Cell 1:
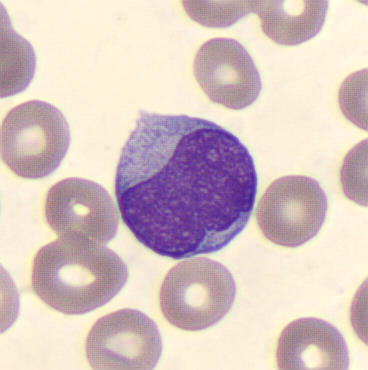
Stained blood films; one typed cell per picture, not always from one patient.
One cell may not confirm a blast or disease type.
Myeloblast.
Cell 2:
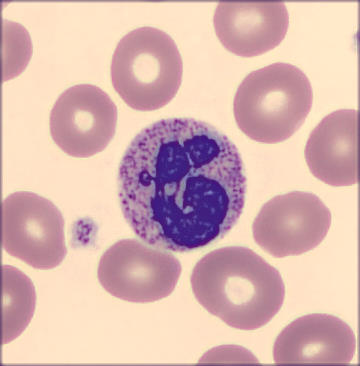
Neutrophil.
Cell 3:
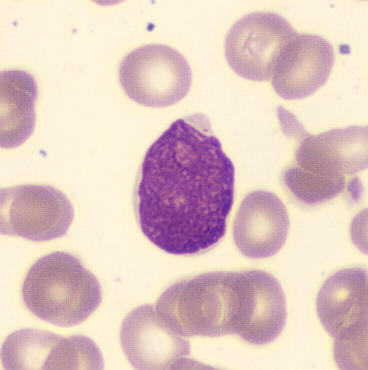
Lymphoblast.
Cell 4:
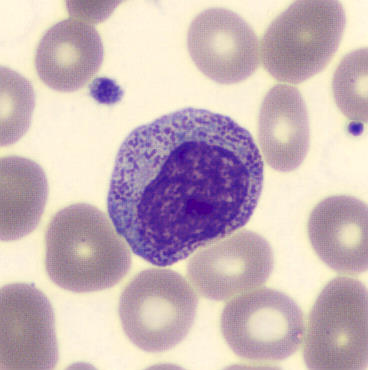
Myelocyte.